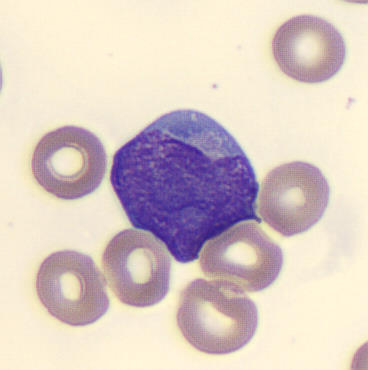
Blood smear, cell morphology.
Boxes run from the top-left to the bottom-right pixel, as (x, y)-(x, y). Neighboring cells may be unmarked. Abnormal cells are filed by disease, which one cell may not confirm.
Myeloblast: (109, 108)-(261, 263)